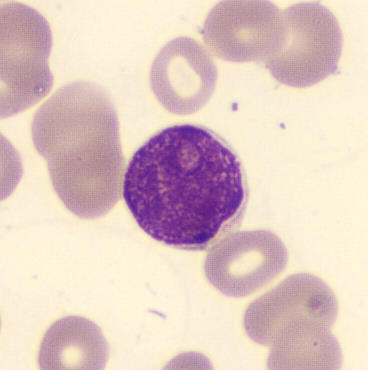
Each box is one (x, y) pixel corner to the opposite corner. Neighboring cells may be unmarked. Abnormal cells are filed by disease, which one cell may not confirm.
Peripheral blood smear.
Myeloblast: (122, 122) to (251, 252)